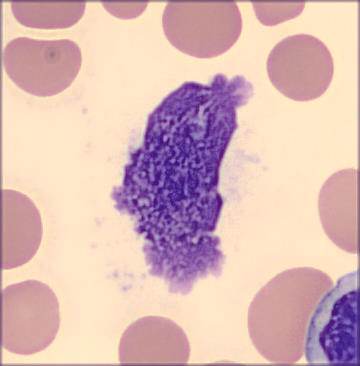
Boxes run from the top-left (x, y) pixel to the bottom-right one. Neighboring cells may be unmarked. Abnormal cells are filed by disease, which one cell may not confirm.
Microscope photo of a blood film.
Lysed cell: (111, 72) to (245, 296)